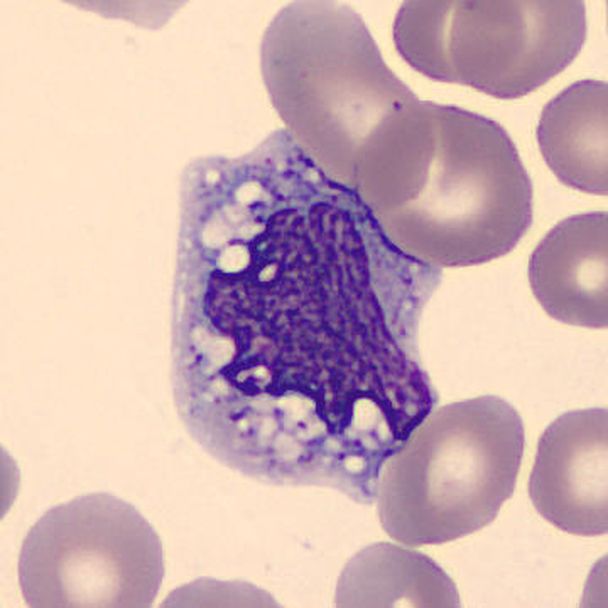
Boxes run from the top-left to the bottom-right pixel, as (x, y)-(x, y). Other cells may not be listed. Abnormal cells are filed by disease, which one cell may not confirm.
Peripheral blood smear.
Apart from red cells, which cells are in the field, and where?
Monocyte: (162, 127)-(441, 501)